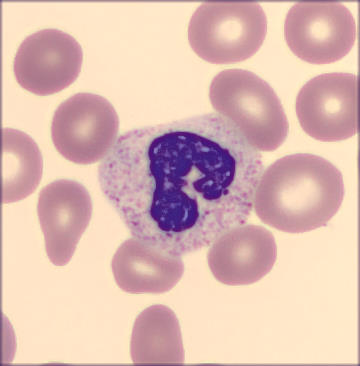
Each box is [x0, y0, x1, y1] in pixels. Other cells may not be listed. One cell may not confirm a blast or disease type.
Microscope photo of a blood film.
[97, 112, 260, 257]: neutrophil